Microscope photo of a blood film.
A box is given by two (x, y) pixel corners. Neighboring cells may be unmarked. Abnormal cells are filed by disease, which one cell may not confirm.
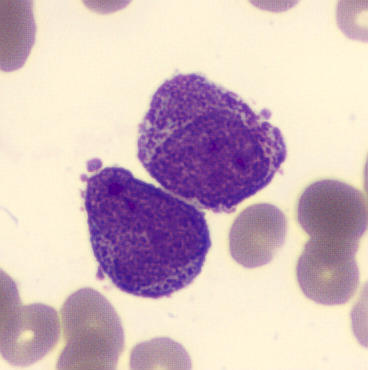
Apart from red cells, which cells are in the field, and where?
Acute promyelocytic leukemia (AML-M3) cell: (79, 164)-(212, 301)
Acute promyelocytic leukemia (AML-M3) cell: (134, 69)-(286, 214)